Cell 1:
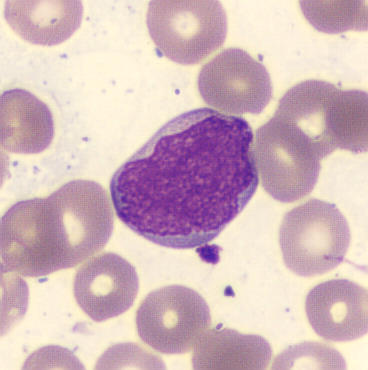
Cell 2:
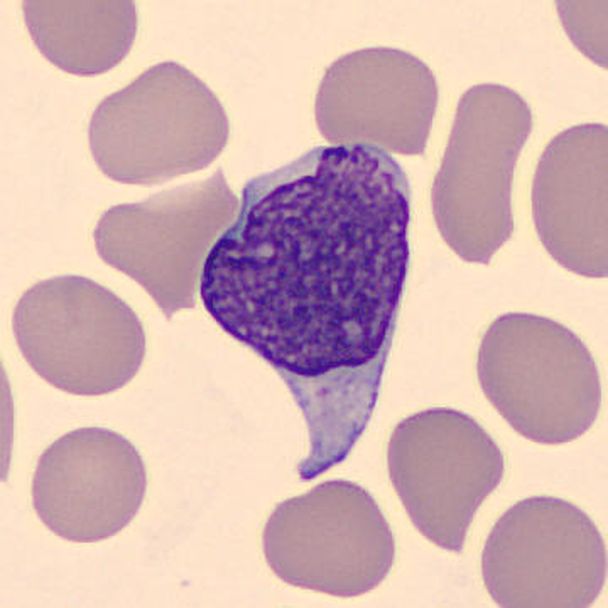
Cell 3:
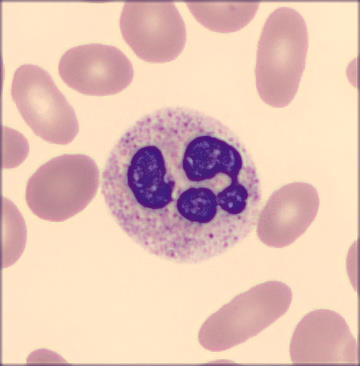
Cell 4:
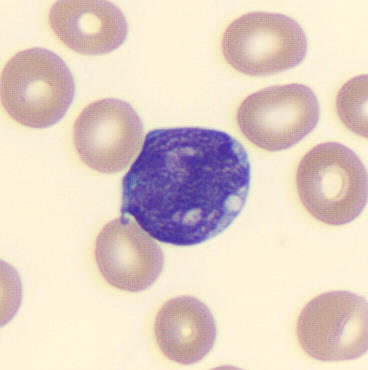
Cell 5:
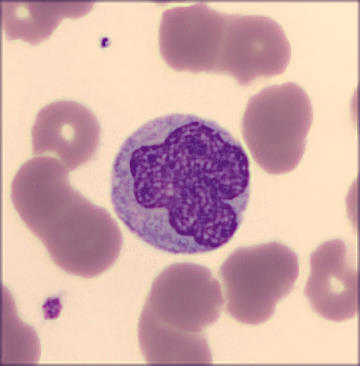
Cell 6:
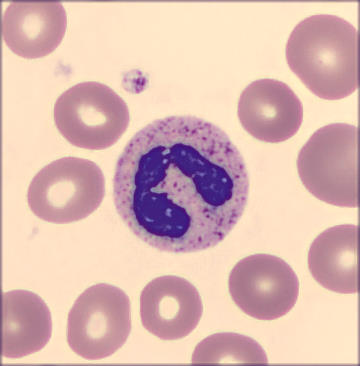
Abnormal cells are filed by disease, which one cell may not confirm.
Separate pictures from peripheral blood smears.
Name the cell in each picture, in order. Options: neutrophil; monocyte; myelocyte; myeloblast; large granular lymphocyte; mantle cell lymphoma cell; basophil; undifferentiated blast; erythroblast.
Cell 1: myeloblast
Cell 2: myeloblast
Cell 3: neutrophil
Cell 4: undifferentiated blast
Cell 5: monocyte
Cell 6: neutrophil